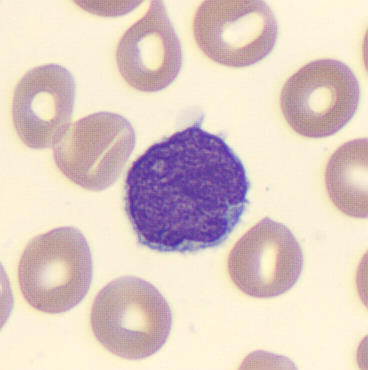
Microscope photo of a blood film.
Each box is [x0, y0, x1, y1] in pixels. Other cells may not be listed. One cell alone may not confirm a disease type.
[122, 121, 254, 259]: mantle cell lymphoma cell